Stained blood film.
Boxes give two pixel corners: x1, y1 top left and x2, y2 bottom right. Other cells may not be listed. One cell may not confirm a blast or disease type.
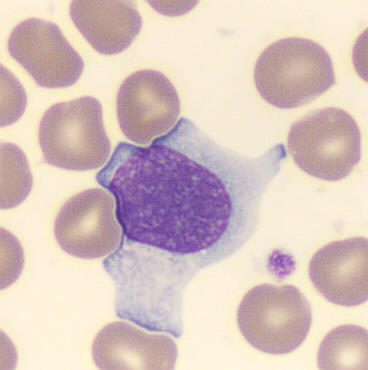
Hyperbasophilic/activated lymphocyte: x1=93 y1=116 x2=276 y2=341